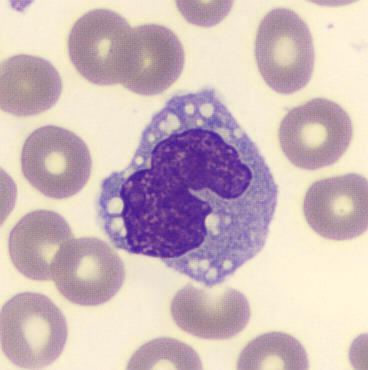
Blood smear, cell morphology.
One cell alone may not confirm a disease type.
The cell is a monocyte.